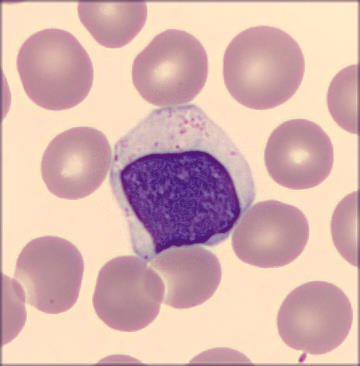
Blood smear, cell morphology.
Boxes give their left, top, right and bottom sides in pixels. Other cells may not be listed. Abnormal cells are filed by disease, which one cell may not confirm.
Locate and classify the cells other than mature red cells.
Large granular lymphocyte: left=110, top=101, right=252, bottom=257